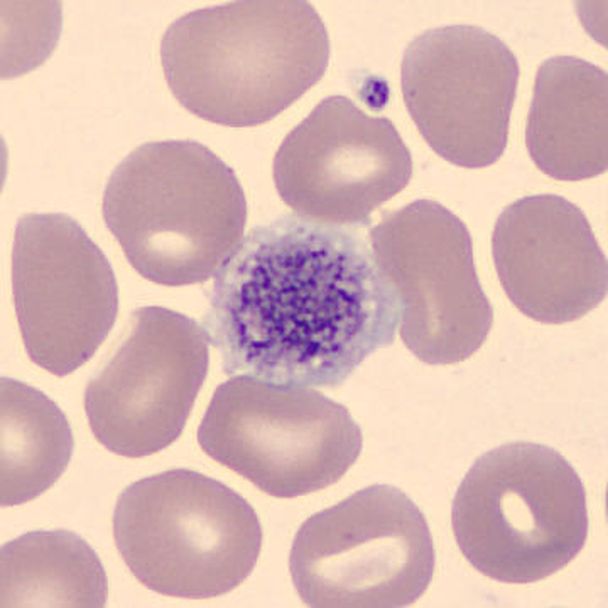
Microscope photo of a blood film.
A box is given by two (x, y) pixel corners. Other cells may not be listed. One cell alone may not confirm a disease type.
Giant platelet: (207, 218)-(398, 396)